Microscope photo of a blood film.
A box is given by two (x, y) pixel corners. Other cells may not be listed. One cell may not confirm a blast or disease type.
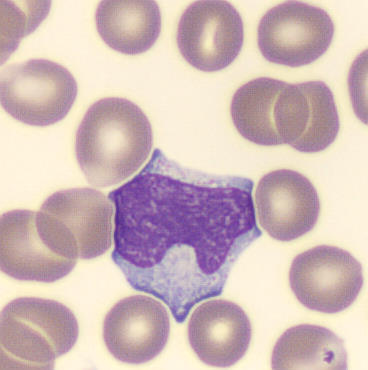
Hyperbasophilic/activated lymphocyte: (102, 147)-(263, 322)